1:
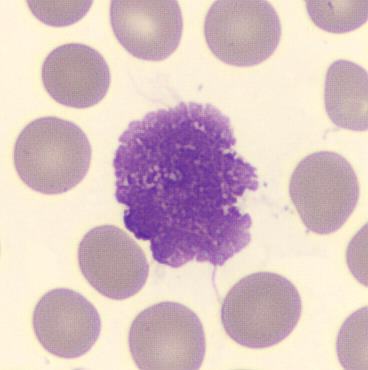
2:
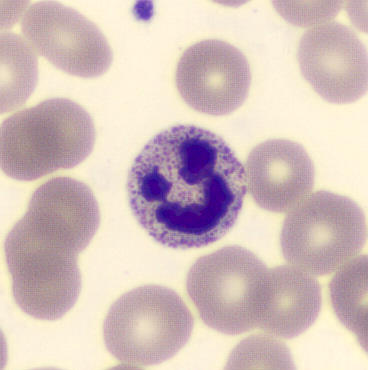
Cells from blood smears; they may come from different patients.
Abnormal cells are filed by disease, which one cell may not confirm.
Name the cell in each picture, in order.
1: lysed cell
2: neutrophil